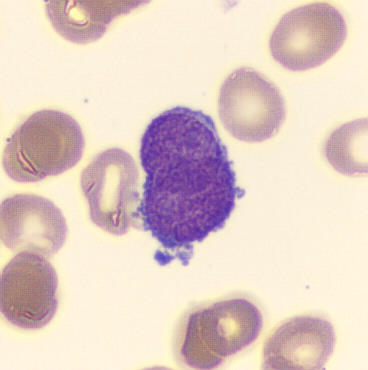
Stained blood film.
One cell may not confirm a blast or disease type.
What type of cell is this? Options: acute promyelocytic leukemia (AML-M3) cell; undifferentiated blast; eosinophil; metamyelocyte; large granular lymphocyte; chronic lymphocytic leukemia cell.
Acute promyelocytic leukemia (AML-M3) cell.